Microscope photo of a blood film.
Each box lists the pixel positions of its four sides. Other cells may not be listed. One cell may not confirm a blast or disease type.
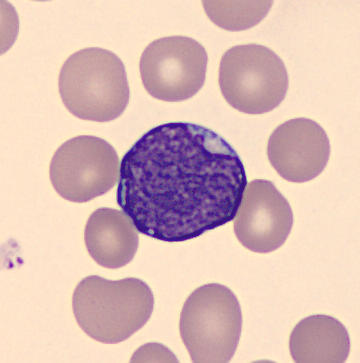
Lymphoblast: left=116, top=118, right=248, bottom=245